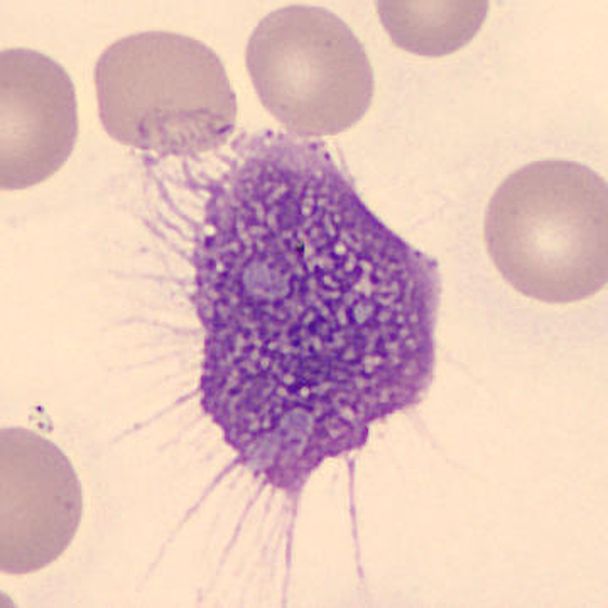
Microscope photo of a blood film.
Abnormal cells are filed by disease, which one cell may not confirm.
This is a lysed cell.